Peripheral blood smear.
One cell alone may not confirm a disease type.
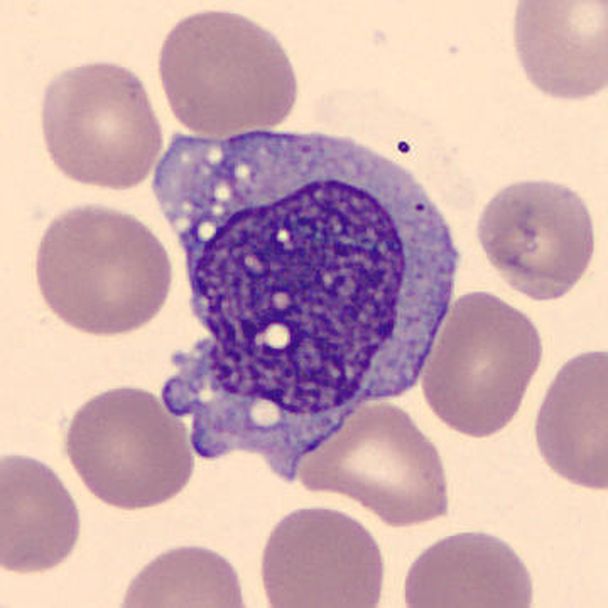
Cell type: monoblast.